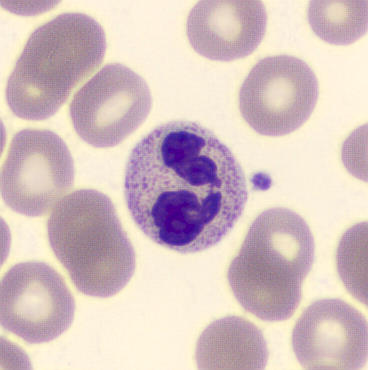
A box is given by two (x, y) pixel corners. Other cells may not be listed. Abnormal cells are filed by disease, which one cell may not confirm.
Microscope photo of a blood film.
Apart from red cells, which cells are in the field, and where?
Neutrophil: (121, 119)-(249, 255)